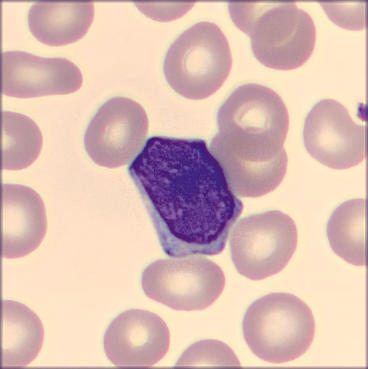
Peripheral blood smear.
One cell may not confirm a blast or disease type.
This is a chronic lymphocytic leukemia cell.